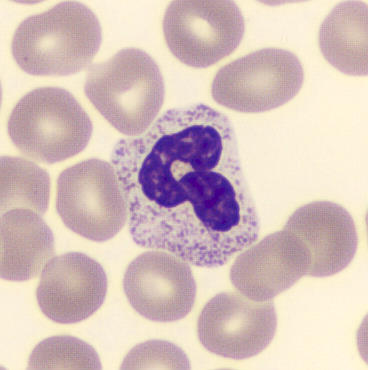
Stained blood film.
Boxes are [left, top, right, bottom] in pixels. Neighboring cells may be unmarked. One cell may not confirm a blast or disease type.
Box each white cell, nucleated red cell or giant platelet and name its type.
Neutrophil: [113, 103, 260, 269]